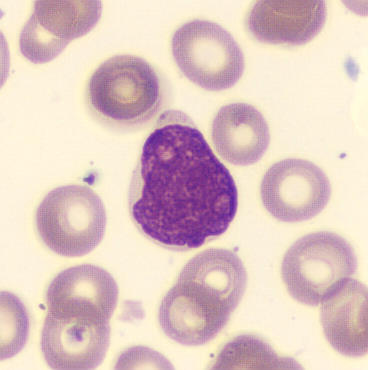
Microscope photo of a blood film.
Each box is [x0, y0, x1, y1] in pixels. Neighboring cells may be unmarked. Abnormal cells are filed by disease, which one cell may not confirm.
Lymphoblast: [126, 107, 239, 252]